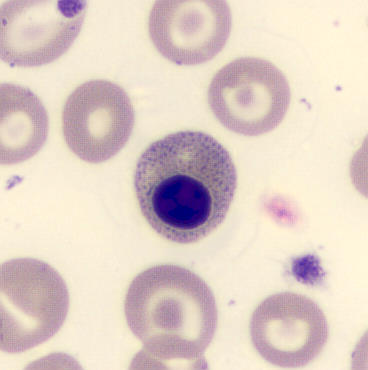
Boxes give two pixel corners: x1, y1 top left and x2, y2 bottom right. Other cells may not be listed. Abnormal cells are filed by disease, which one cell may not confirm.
Blood smear, cell morphology.
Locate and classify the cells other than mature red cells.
Erythroblast: x1=133 y1=126 x2=238 y2=244